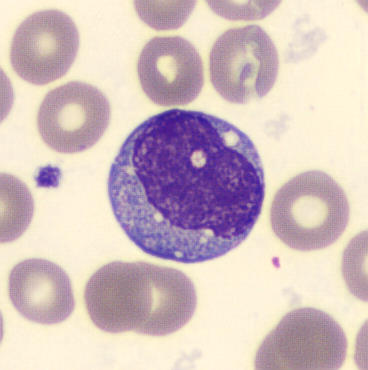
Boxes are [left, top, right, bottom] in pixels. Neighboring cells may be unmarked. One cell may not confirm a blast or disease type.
Blood smear, cell morphology.
Monocyte: [104, 107, 268, 266]